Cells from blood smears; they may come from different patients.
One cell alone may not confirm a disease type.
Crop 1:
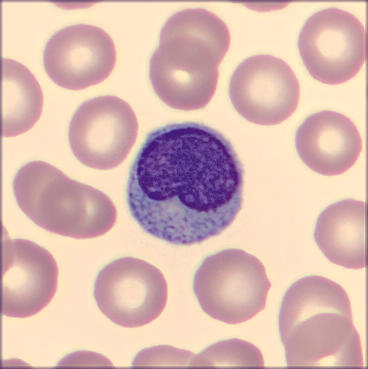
Lymphocyte.
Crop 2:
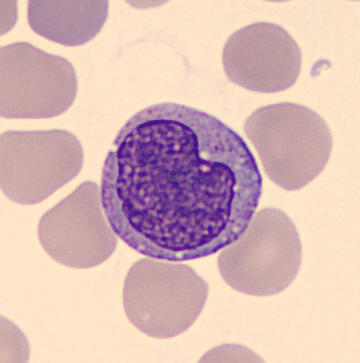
Monoblast.
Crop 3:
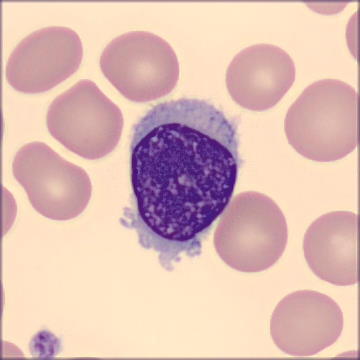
Mantle cell lymphoma cell.
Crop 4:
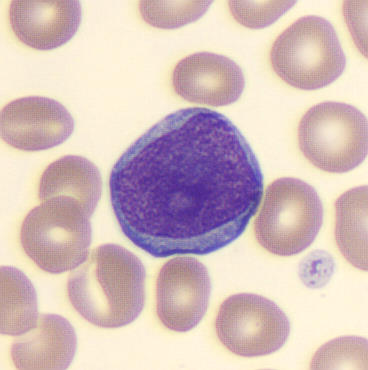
Myeloblast.